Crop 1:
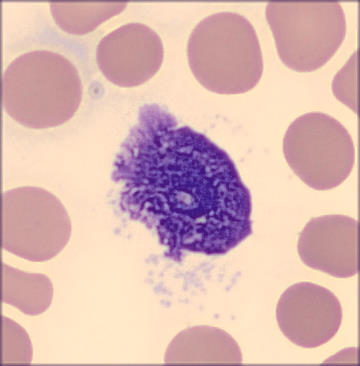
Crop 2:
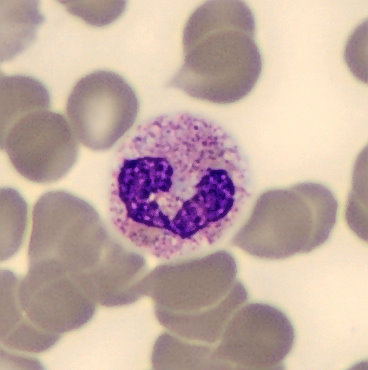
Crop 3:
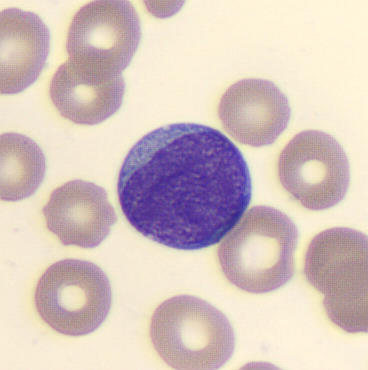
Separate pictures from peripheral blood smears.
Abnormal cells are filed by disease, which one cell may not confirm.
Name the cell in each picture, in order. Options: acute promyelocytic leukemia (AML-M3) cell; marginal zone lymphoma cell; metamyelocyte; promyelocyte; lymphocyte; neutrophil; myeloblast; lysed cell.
Crop 1: lysed cell
Crop 2: neutrophil
Crop 3: myeloblast